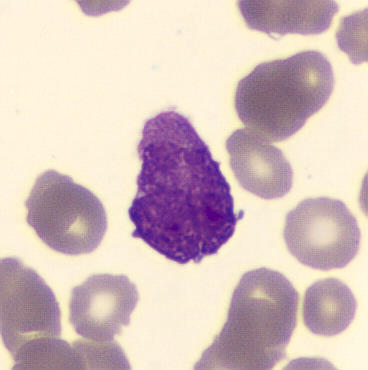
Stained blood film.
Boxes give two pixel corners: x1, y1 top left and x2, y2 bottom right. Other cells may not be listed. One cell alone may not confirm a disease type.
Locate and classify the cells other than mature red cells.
Acute promyelocytic leukemia (AML-M3) cell: x1=126 y1=108 x2=238 y2=266